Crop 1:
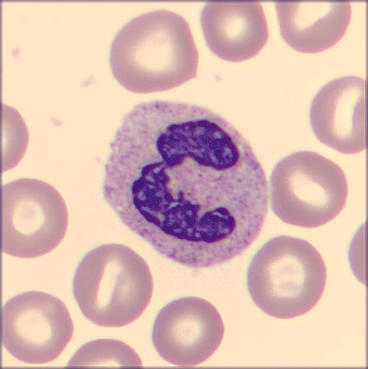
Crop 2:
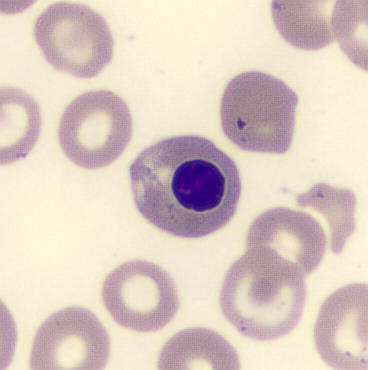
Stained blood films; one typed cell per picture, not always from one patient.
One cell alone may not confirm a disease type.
Crop 1: neutrophil
Crop 2: erythroblast